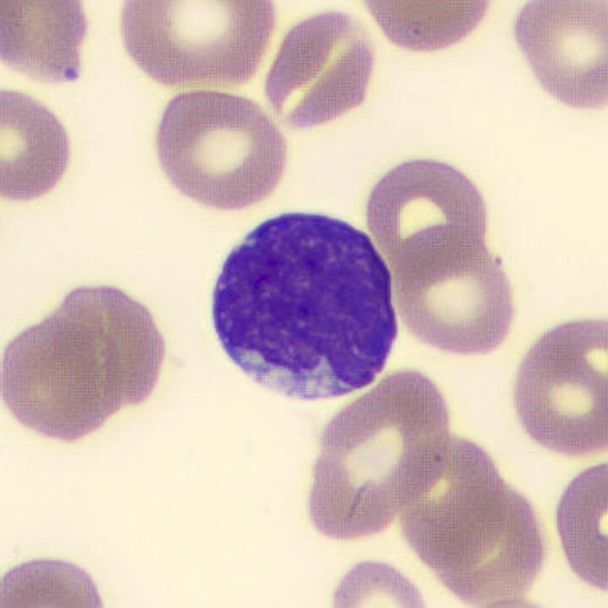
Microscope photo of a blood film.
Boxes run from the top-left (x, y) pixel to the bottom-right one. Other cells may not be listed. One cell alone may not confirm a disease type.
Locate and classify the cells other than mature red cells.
Undifferentiated blast: (207, 207) to (400, 406)